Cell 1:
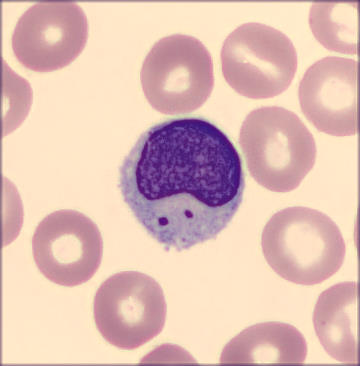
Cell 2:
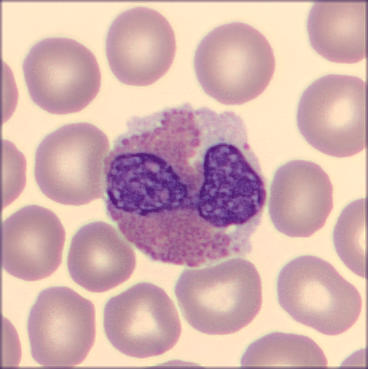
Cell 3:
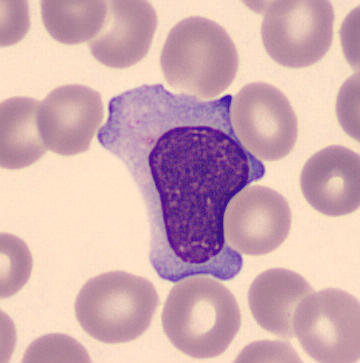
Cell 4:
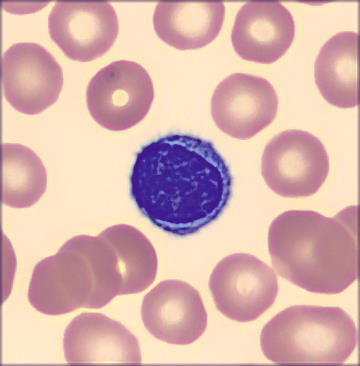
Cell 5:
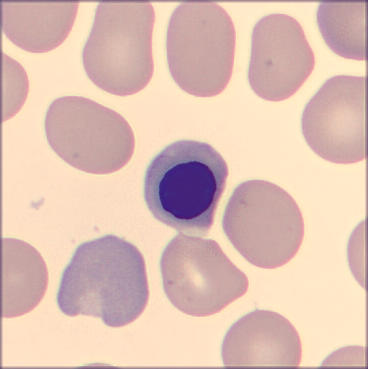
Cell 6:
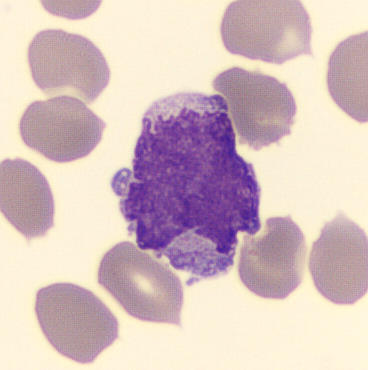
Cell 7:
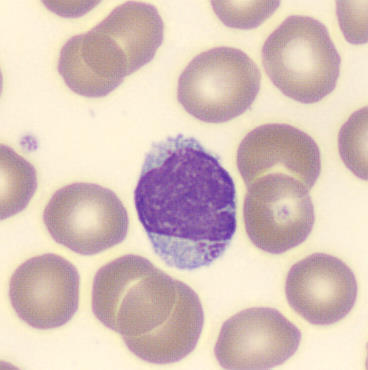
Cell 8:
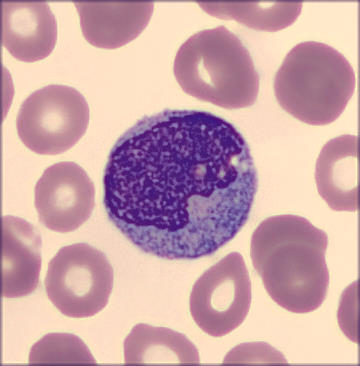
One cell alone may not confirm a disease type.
Stained blood films; one typed cell per picture, not always from one patient.
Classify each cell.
Cell 1: large granular lymphocyte
Cell 2: eosinophil
Cell 3: hyperbasophilic/activated lymphocyte
Cell 4: lymphocyte
Cell 5: erythroblast
Cell 6: acute promyelocytic leukemia (AML-M3) cell
Cell 7: large granular lymphocyte
Cell 8: monocyte